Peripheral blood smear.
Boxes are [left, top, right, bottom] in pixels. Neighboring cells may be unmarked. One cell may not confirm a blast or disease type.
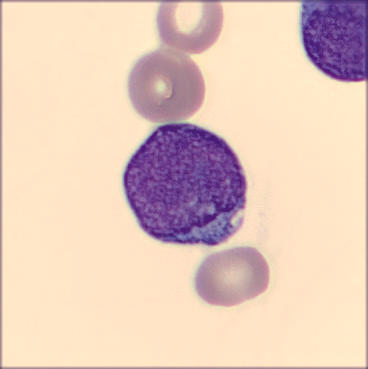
Undifferentiated blast: [120, 122, 249, 249]